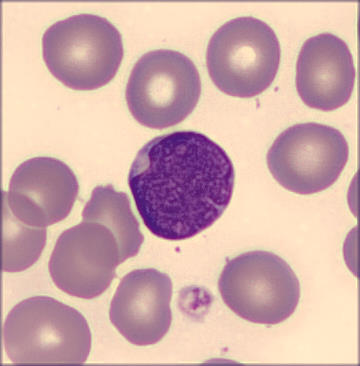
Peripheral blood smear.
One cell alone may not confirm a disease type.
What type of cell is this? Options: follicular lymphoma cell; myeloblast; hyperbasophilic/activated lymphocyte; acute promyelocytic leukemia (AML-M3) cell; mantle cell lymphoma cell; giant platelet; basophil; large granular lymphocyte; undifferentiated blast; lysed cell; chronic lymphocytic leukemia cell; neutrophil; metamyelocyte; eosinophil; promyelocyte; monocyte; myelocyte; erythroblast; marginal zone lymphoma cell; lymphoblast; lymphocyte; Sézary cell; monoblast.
Follicular lymphoma cell.